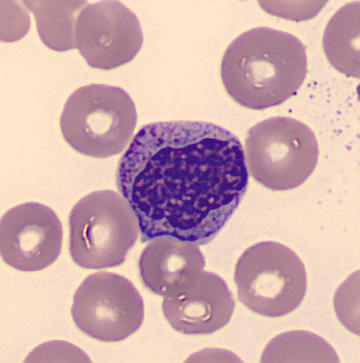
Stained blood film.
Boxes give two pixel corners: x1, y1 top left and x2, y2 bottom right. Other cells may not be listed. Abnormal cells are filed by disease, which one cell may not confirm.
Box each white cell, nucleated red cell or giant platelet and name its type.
Myelocyte: x1=116 y1=117 x2=251 y2=247